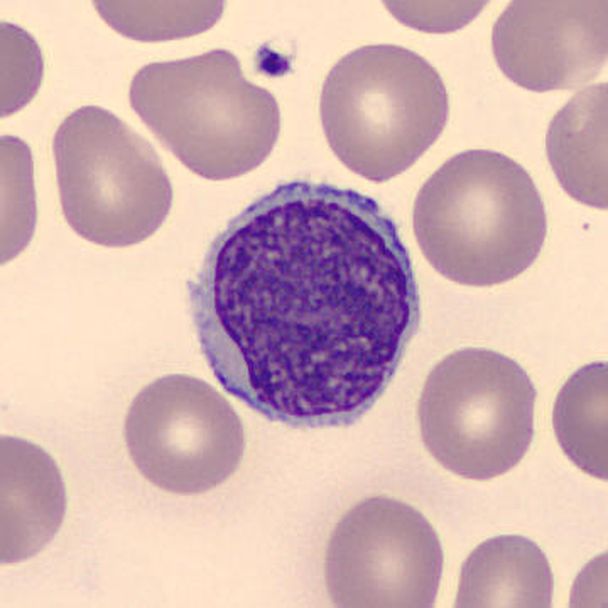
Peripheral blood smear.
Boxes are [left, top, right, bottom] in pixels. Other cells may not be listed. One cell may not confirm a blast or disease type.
[189, 176, 423, 428]: marginal zone lymphoma cell